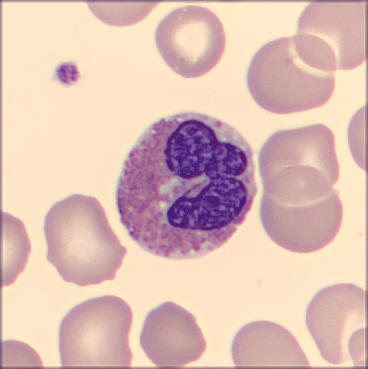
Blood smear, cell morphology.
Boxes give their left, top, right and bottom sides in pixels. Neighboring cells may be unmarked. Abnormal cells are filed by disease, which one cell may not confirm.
left=114, top=108, right=258, bottom=262: eosinophil